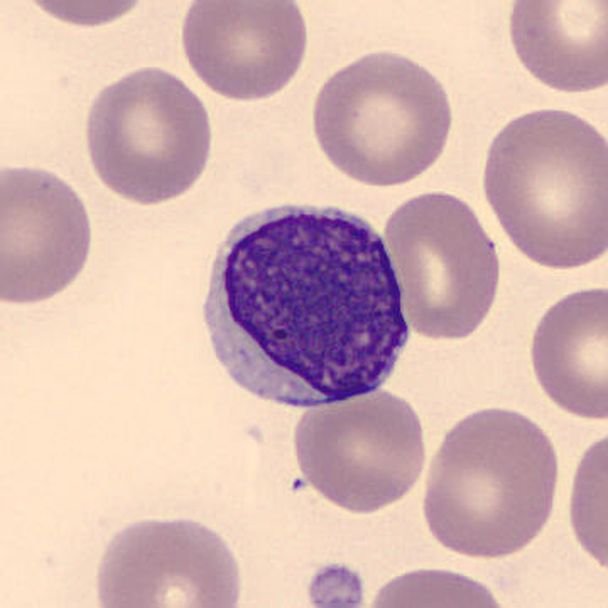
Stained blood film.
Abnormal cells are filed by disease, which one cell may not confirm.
This is a marginal zone lymphoma cell.